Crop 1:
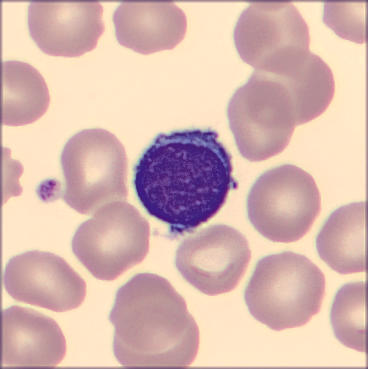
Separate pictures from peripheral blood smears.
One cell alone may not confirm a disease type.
Lymphocyte.
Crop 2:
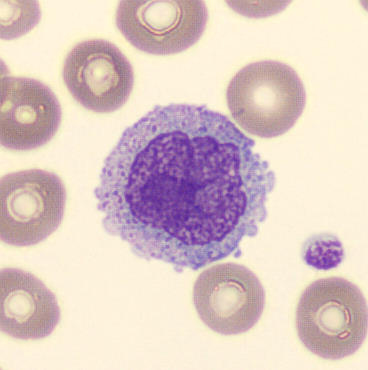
Monoblast.